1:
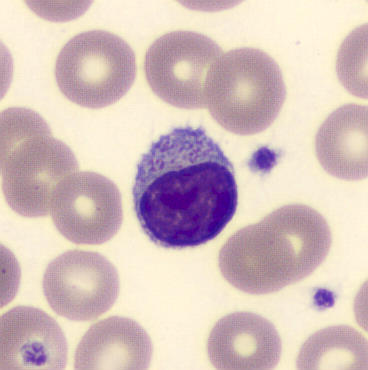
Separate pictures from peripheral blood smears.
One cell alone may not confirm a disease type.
Large granular lymphocyte.
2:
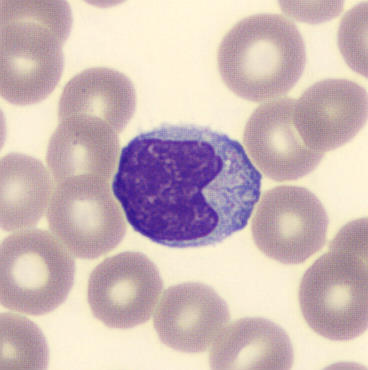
Hyperbasophilic/activated lymphocyte.
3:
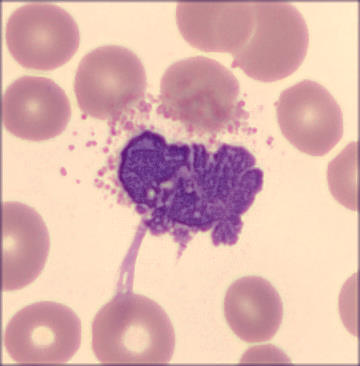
Lysed cell.
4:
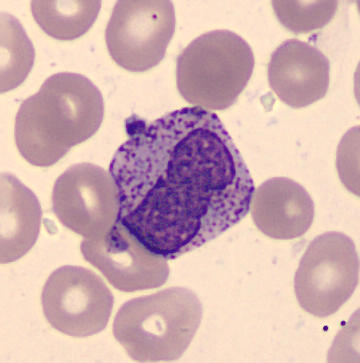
Metamyelocyte.